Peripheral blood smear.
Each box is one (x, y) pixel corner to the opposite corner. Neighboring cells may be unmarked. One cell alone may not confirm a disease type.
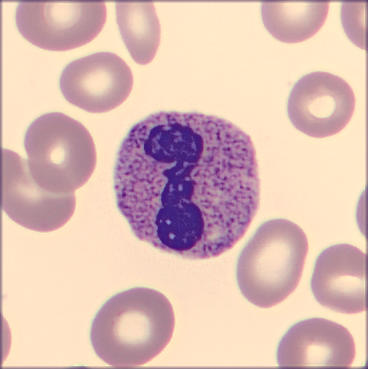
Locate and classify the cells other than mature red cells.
Neutrophil: (111, 106) to (261, 259)